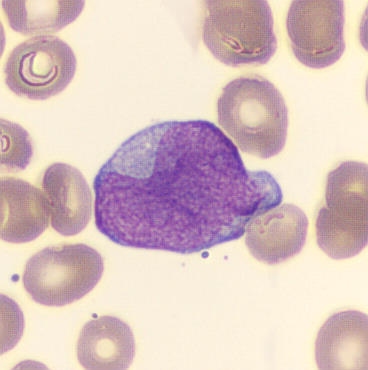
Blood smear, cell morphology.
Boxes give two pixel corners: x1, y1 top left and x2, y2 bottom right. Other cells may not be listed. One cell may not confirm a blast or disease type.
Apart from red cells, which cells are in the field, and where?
Acute promyelocytic leukemia (AML-M3) cell: x1=86 y1=115 x2=273 y2=258